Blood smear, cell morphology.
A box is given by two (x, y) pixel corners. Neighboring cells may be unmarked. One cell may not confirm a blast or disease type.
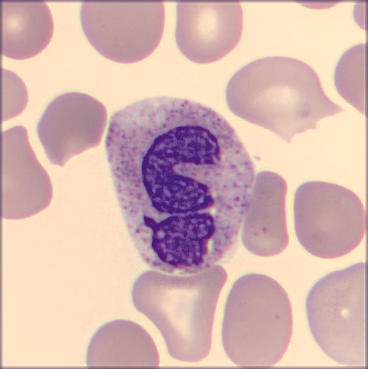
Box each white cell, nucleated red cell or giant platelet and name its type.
Neutrophil: (104, 95)-(254, 277)